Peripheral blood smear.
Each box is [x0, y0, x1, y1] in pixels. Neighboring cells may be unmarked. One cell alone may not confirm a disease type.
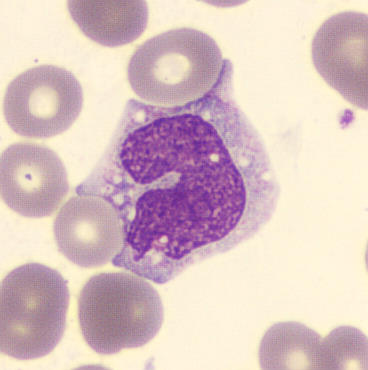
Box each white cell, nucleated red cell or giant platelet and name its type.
Monocyte: [81, 86, 275, 286]